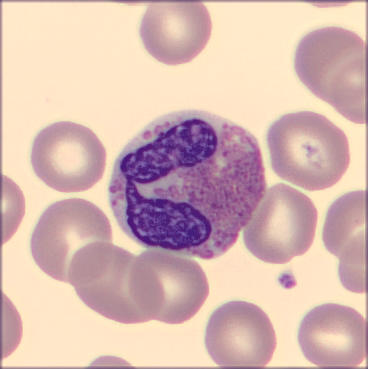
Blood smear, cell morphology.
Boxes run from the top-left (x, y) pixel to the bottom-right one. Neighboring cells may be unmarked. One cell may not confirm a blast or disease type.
Eosinophil: (107, 107) to (266, 259)